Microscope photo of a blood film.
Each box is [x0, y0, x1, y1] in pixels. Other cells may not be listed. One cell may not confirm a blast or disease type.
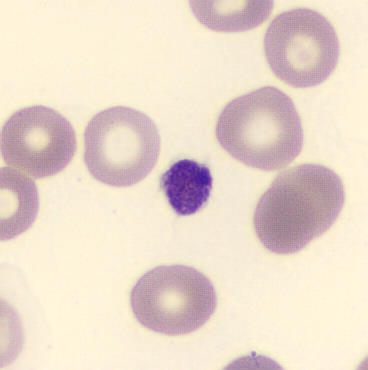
Giant platelet: [160, 157, 215, 216]